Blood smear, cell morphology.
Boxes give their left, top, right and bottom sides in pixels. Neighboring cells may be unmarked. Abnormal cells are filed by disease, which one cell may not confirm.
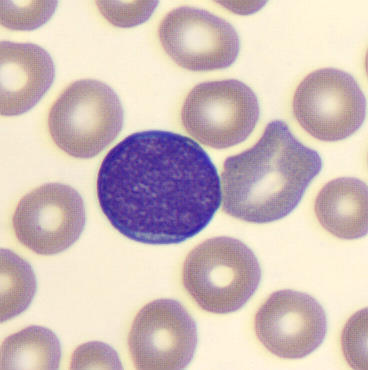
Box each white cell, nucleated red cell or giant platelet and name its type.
Undifferentiated blast: left=93, top=125, right=225, bottom=249